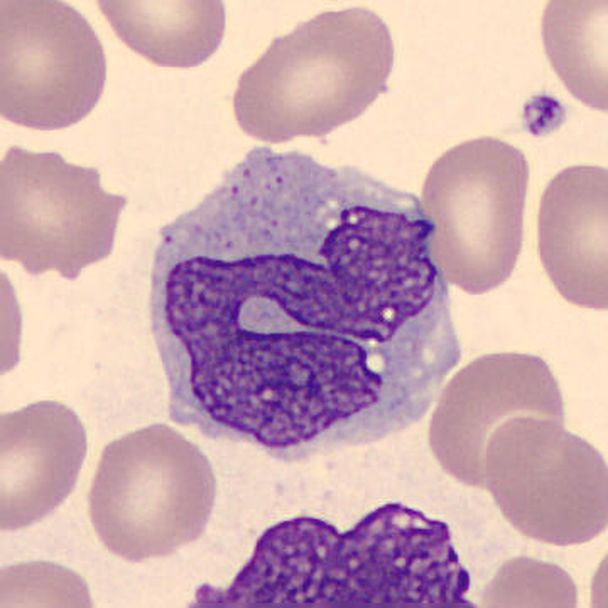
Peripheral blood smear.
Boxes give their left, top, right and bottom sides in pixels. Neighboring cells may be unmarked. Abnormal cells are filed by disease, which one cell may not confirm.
Monocyte: left=147, top=143, right=451, bottom=470